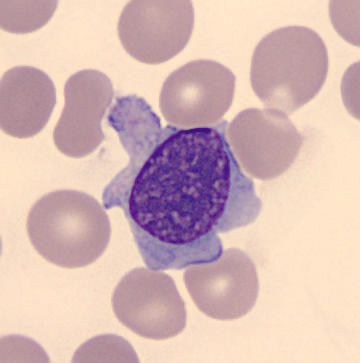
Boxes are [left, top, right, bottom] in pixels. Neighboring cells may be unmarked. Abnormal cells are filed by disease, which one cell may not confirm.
Microscope photo of a blood film.
[104, 112, 259, 271]: hyperbasophilic/activated lymphocyte